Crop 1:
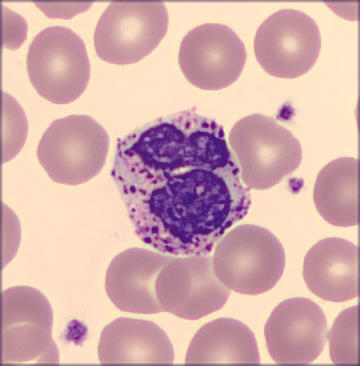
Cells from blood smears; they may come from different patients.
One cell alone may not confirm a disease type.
Basophil.
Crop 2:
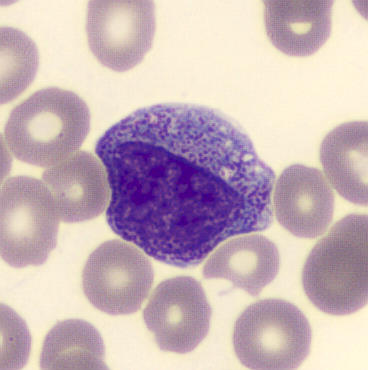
Promyelocyte.
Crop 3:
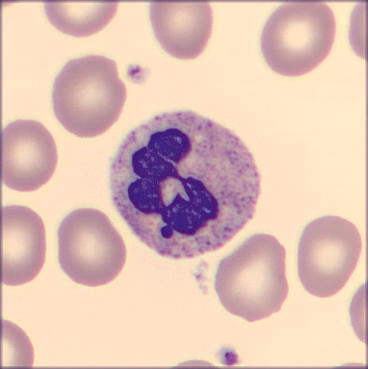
Neutrophil.